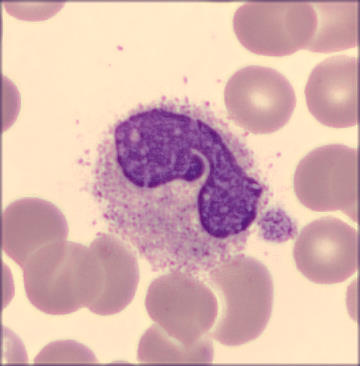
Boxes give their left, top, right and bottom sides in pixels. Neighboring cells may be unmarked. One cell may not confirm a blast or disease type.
Peripheral blood smear.
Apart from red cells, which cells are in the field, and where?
Lysed cell: left=88, top=96, right=266, bottom=276